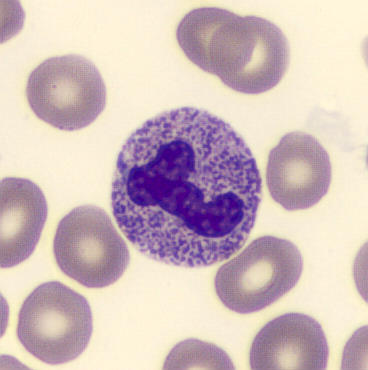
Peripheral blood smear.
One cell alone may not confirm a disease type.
This is a neutrophil.